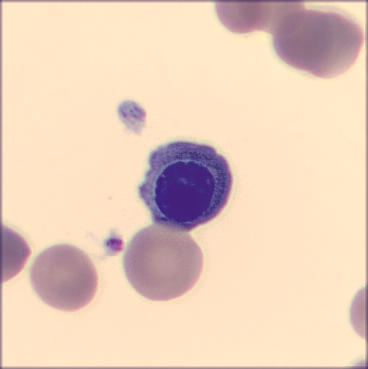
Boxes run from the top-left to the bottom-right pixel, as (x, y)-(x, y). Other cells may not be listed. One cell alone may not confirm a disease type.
Stained blood film.
(137, 139)-(235, 231): erythroblast